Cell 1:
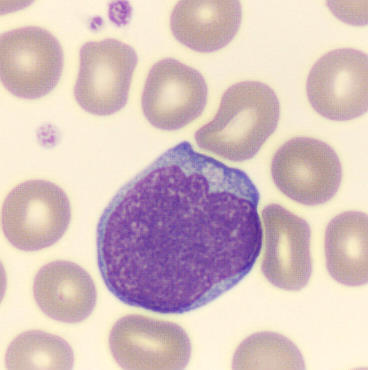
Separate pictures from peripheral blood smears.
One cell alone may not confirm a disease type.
Hyperbasophilic/activated lymphocyte.
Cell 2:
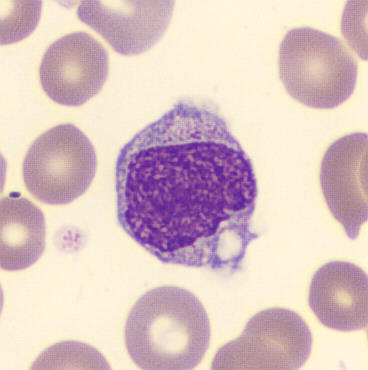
Monocyte.
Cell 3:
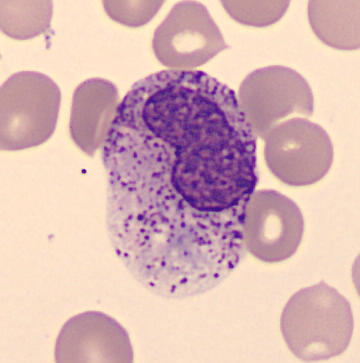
Metamyelocyte.